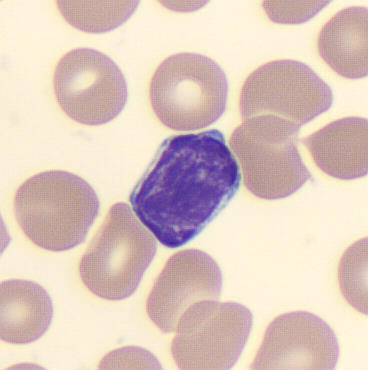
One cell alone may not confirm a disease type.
Microscope photo of a blood film.
The cell is a chronic lymphocytic leukemia cell.